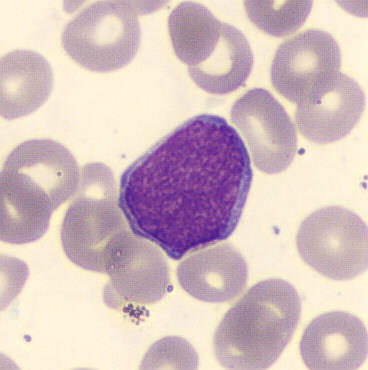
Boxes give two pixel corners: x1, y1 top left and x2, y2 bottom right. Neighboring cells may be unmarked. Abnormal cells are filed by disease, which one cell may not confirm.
Peripheral blood smear.
x1=117 y1=111 x2=257 y2=260: myeloblast